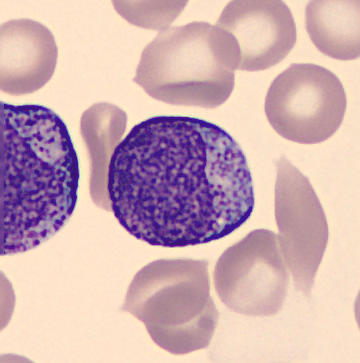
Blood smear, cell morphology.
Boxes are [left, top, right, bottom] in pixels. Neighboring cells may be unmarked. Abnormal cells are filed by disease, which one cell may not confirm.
Myelocyte: [104, 114, 255, 249]